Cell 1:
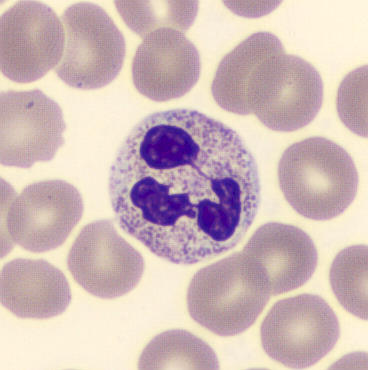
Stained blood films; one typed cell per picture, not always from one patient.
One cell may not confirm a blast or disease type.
Neutrophil.
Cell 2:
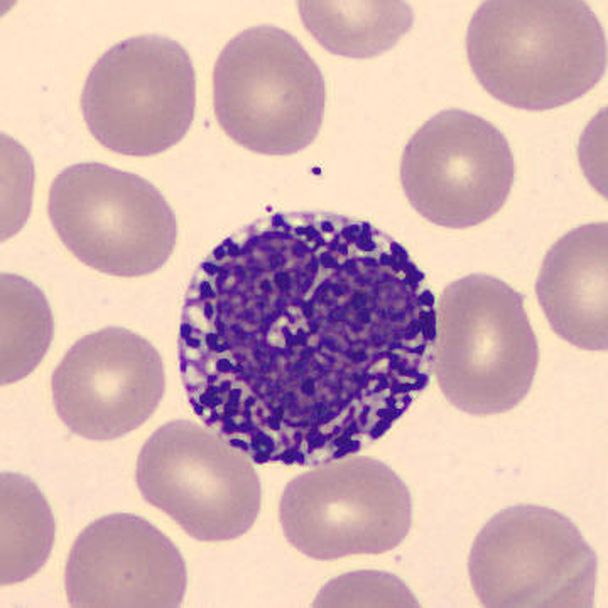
Basophil.